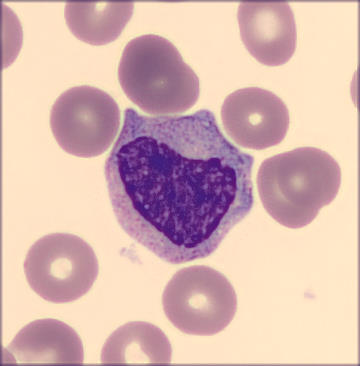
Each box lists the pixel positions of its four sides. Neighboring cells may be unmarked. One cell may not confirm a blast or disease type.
Blood smear, cell morphology.
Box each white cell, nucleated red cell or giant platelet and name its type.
Myelocyte: left=101, top=107, right=253, bottom=264